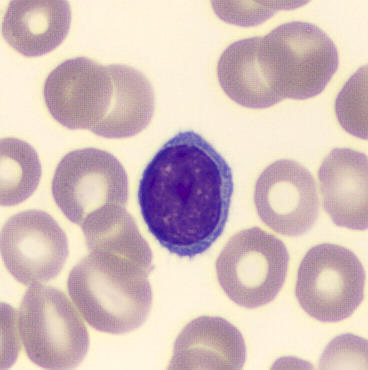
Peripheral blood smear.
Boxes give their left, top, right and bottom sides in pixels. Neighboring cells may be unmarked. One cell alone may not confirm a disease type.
Marginal zone lymphoma cell: left=135, top=128, right=236, bottom=258